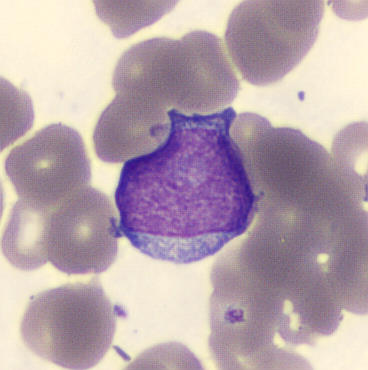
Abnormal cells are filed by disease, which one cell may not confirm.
Stained blood film.
Cell type: undifferentiated blast.